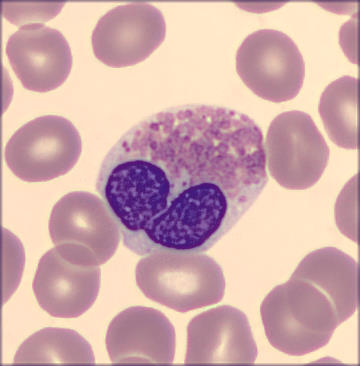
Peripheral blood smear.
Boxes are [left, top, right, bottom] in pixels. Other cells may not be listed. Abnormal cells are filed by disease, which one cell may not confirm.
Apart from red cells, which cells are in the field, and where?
Eosinophil: [96, 100, 270, 259]